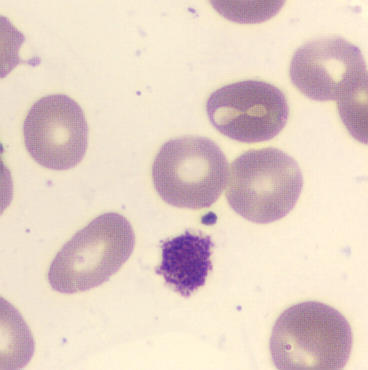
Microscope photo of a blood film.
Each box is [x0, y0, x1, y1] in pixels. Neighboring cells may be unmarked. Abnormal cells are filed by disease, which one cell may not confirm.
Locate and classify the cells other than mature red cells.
Giant platelet: [153, 229, 215, 297]